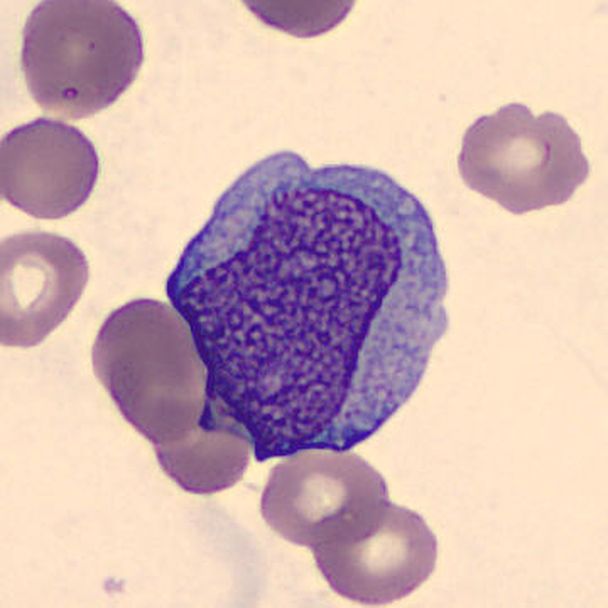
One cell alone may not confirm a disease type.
Microscope photo of a blood film.
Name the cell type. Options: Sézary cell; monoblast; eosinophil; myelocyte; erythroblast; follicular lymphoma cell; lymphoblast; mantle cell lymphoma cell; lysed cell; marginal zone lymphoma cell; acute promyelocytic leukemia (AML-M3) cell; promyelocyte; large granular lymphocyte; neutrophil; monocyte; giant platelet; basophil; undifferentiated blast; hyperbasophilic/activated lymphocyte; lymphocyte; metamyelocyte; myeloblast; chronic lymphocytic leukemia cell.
Myeloblast.